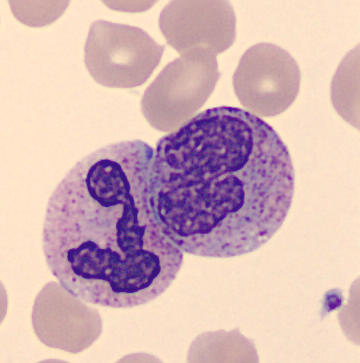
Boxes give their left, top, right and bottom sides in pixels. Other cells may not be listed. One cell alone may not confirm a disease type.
Microscope photo of a blood film.
Metamyelocyte: left=148, top=105, right=296, bottom=258